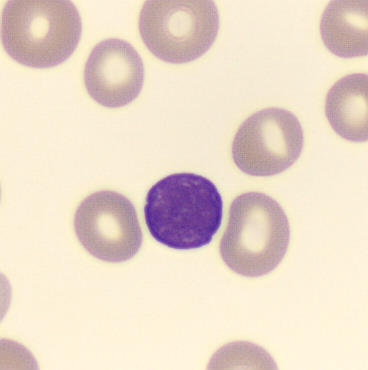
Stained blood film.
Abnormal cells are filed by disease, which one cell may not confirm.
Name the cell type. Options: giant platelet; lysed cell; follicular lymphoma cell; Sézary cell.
This is a follicular lymphoma cell.